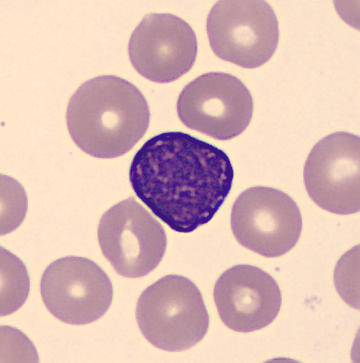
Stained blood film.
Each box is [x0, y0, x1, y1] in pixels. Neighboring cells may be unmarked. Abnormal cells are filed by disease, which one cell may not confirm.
Lymphocyte: [116, 114, 224, 218]